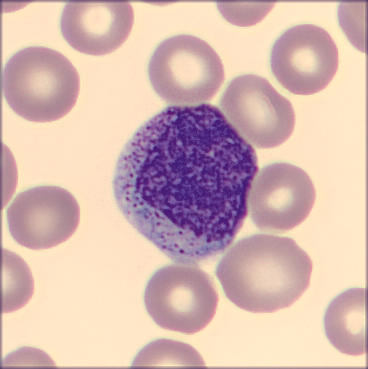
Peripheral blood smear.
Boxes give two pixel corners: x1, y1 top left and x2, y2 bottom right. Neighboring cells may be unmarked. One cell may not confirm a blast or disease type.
Myelocyte: x1=111 y1=102 x2=258 y2=261